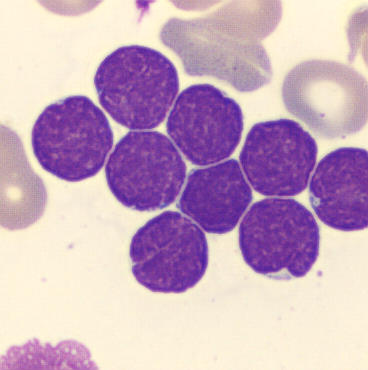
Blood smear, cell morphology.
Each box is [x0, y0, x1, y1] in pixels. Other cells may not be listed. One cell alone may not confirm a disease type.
Follicular lymphoma cell: [32, 78, 112, 182]
Follicular lymphoma cell: [98, 20, 183, 117]
Follicular lymphoma cell: [105, 214, 219, 287]
Follicular lymphoma cell: [165, 76, 247, 151]
Follicular lymphoma cell: [228, 204, 325, 274]
Follicular lymphoma cell: [231, 137, 316, 190]
Follicular lymphoma cell: [243, 100, 325, 194]
7 cells are marked: follicular lymphoma cell (7).